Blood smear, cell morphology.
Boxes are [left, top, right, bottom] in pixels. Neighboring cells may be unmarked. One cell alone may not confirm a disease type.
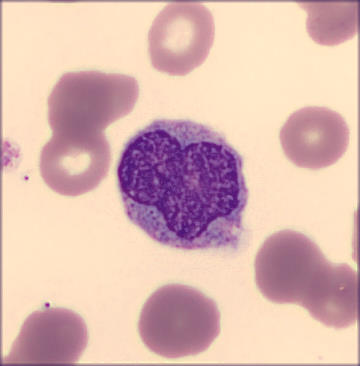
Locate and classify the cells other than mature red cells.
Monocyte: [114, 116, 250, 256]